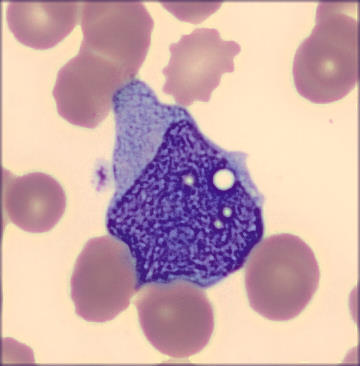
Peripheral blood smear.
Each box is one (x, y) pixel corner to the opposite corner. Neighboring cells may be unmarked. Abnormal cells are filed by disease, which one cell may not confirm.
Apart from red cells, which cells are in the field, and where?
Myeloblast: (104, 80) to (264, 294)